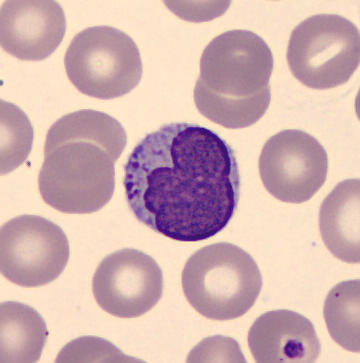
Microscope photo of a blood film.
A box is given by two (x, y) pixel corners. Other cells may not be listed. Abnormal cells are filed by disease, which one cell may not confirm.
(122, 120)-(241, 243): large granular lymphocyte